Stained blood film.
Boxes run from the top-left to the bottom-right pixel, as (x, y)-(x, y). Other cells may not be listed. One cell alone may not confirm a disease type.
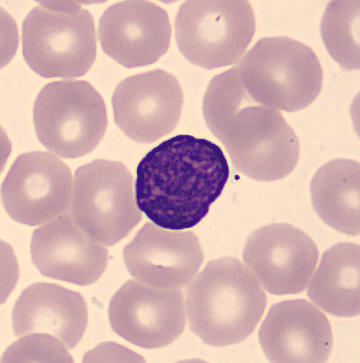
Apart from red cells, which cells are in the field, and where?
Follicular lymphoma cell: (133, 132)-(229, 230)